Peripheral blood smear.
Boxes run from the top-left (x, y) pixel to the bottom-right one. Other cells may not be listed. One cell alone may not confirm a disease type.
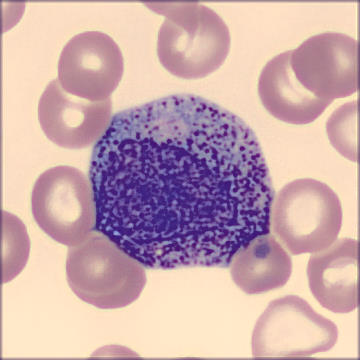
(85, 90) to (276, 272): promyelocyte